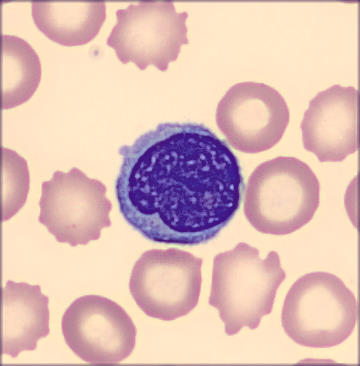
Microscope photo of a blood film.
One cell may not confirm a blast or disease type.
This is a follicular lymphoma cell.